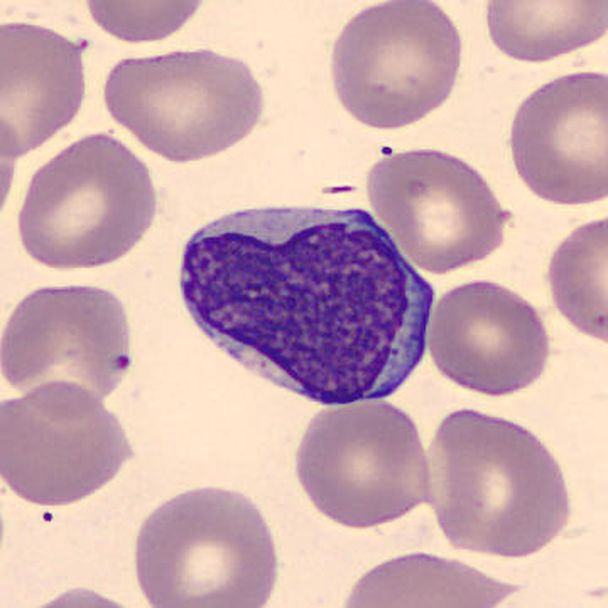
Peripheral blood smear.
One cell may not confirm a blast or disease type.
Marginal zone lymphoma cell.